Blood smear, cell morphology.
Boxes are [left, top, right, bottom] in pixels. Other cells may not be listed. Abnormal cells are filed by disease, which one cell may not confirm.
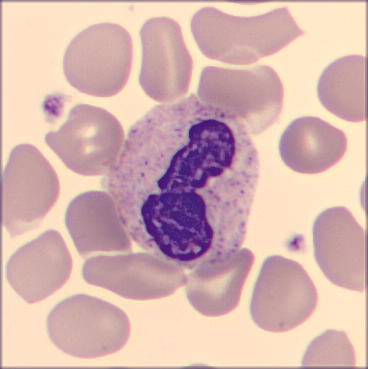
Neutrophil: [105, 96, 261, 281]